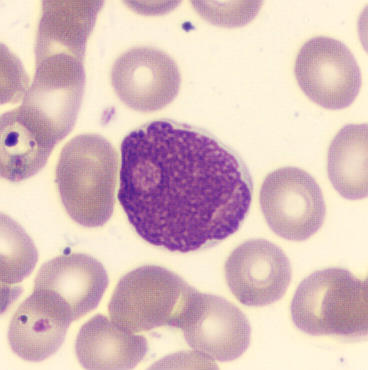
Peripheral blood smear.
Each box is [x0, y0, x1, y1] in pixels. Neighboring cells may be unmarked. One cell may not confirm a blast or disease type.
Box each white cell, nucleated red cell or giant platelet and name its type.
Lymphoblast: [114, 116, 255, 256]